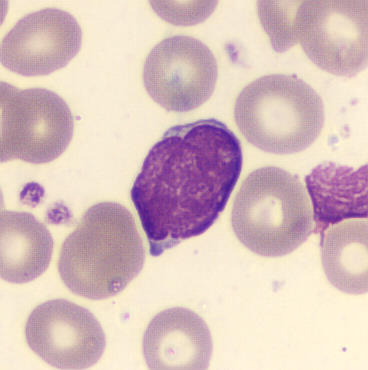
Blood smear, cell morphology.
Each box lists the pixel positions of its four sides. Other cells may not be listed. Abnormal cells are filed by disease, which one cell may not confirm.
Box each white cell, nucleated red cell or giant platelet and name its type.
Mantle cell lymphoma cell: left=129, top=116, right=245, bottom=257